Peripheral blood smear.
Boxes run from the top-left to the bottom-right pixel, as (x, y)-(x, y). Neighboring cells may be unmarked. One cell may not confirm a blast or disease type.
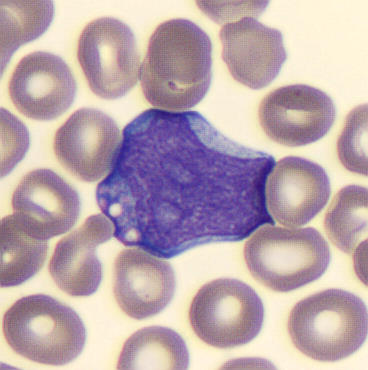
Undifferentiated blast: (66, 80)-(284, 258)